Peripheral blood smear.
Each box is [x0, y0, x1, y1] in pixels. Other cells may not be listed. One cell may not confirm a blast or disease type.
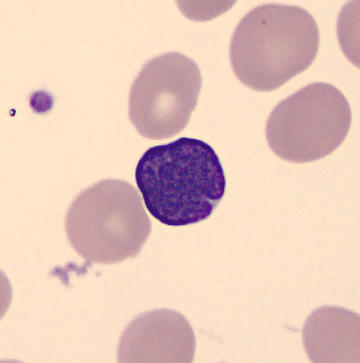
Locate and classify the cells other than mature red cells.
Follicular lymphoma cell: [134, 135, 227, 225]